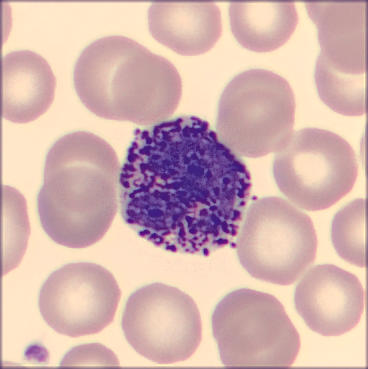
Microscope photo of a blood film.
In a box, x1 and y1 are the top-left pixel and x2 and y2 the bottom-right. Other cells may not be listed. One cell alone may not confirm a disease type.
Basophil: x1=116 y1=114 x2=253 y2=258